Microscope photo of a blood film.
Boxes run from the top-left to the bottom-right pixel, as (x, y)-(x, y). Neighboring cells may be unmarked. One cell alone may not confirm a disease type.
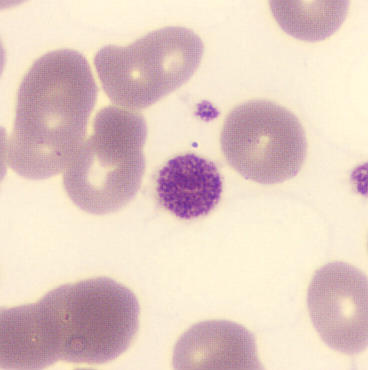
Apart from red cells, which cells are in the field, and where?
Giant platelet: (154, 153)-(224, 221)